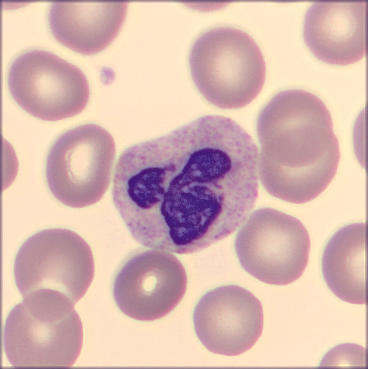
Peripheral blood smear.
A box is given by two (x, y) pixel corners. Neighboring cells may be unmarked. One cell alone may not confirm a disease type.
Neutrophil: (112, 115)-(260, 258)